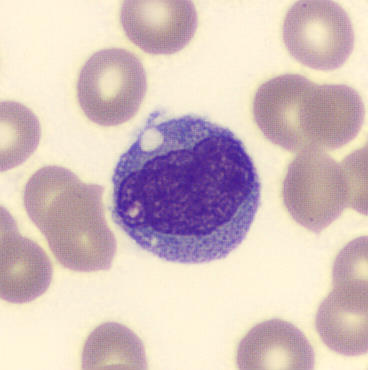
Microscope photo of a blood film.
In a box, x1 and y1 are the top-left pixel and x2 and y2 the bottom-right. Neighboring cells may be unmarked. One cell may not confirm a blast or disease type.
Monocyte: x1=108 y1=110 x2=264 y2=266